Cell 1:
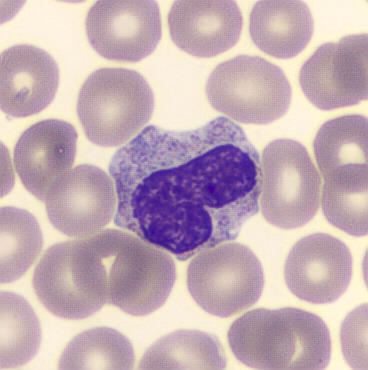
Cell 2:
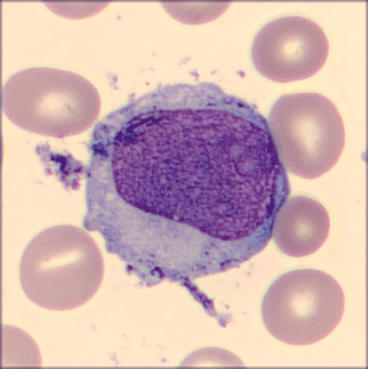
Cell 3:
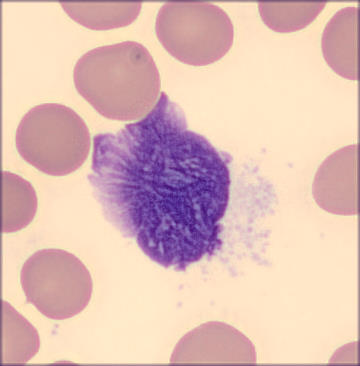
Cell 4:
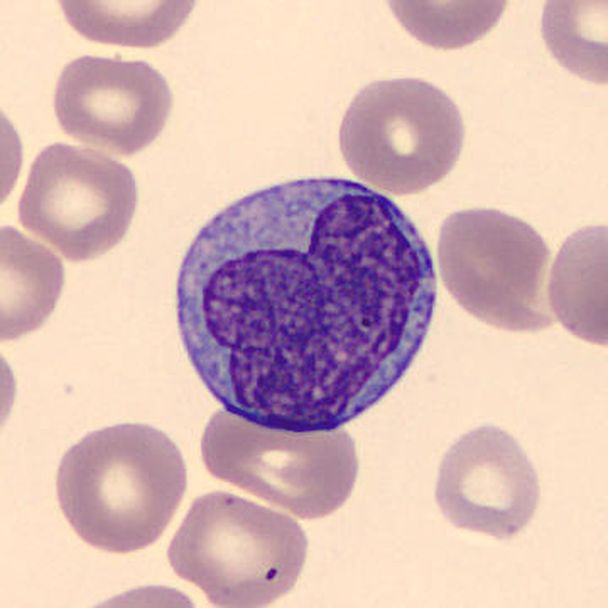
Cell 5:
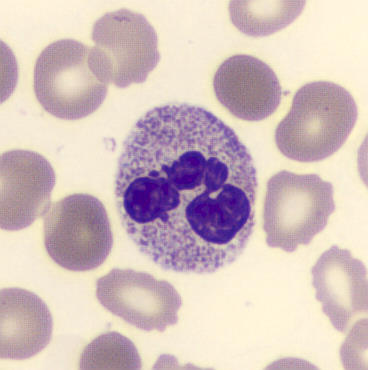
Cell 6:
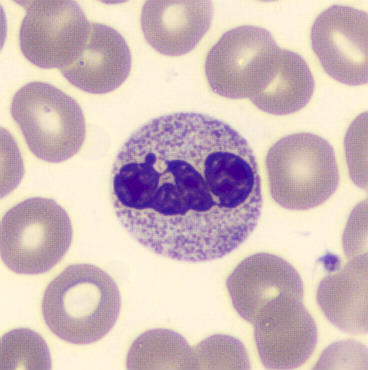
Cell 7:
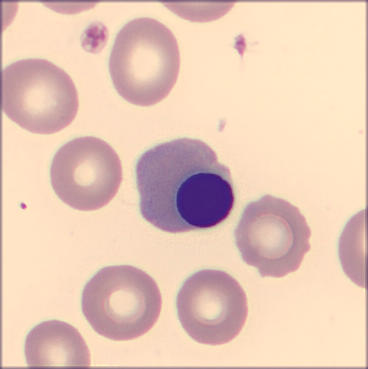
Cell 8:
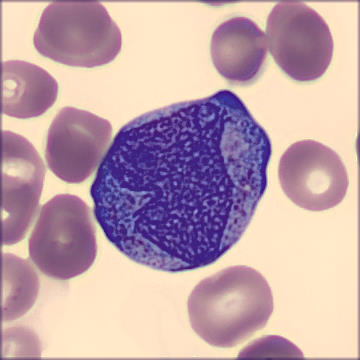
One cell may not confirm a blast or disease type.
Cells from blood smears; they may come from different patients.
Cell 1: metamyelocyte
Cell 2: monoblast
Cell 3: lysed cell
Cell 4: monoblast
Cell 5: neutrophil
Cell 6: neutrophil
Cell 7: erythroblast
Cell 8: acute promyelocytic leukemia (AML-M3) cell